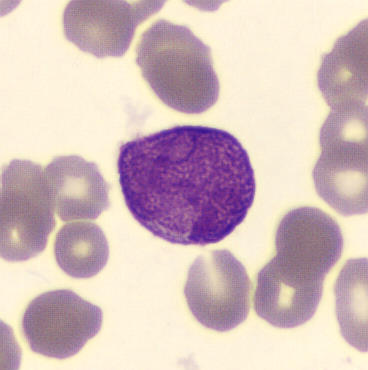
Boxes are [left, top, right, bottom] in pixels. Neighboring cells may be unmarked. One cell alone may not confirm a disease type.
Peripheral blood smear.
Acute promyelocytic leukemia (AML-M3) cell: [116, 122, 259, 249]